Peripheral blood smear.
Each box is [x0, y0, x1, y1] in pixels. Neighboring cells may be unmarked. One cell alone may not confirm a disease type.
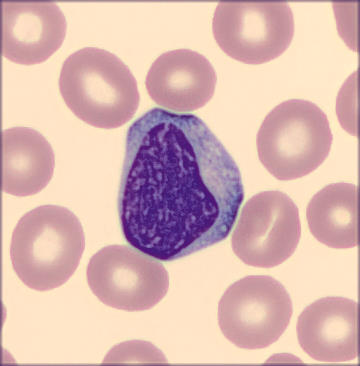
Hyperbasophilic/activated lymphocyte: [113, 107, 244, 262]